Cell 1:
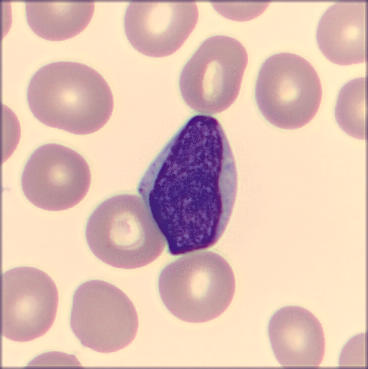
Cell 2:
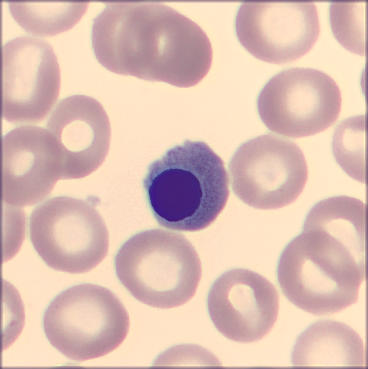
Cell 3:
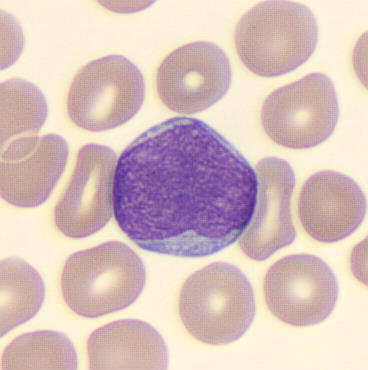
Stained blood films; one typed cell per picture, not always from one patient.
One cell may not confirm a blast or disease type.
Cell 1: chronic lymphocytic leukemia cell
Cell 2: erythroblast
Cell 3: mantle cell lymphoma cell